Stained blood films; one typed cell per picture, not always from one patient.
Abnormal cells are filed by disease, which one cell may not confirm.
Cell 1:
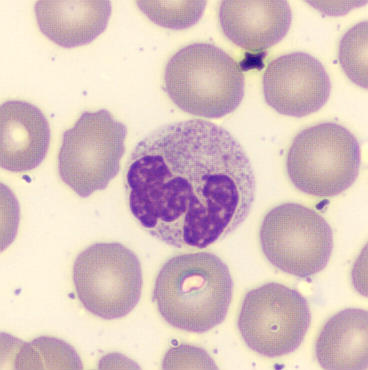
Neutrophil.
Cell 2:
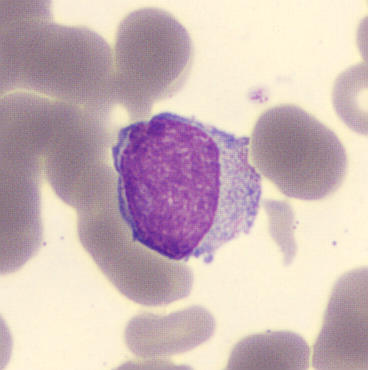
Undifferentiated blast.
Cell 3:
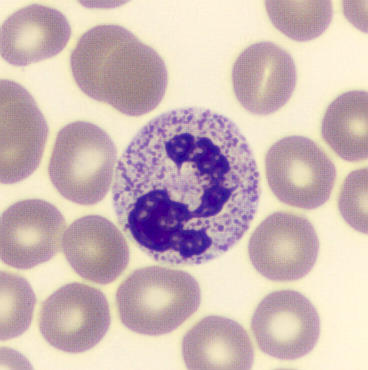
Neutrophil.
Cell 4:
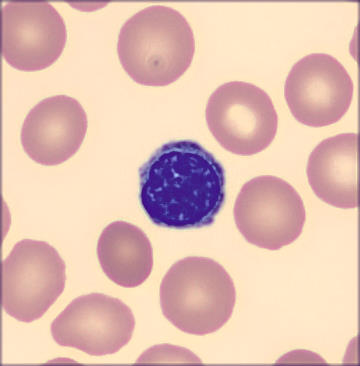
Lymphocyte.
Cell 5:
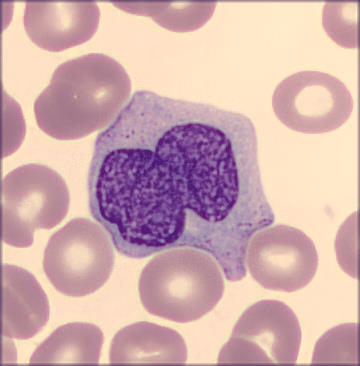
Monocyte.
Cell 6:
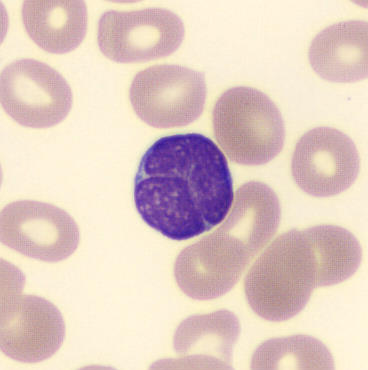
Mantle cell lymphoma cell.